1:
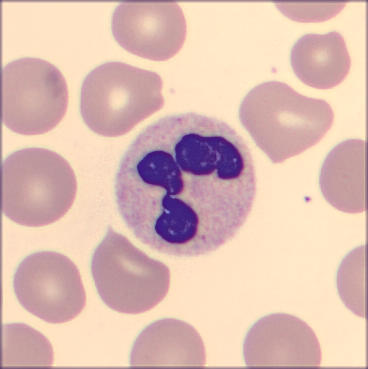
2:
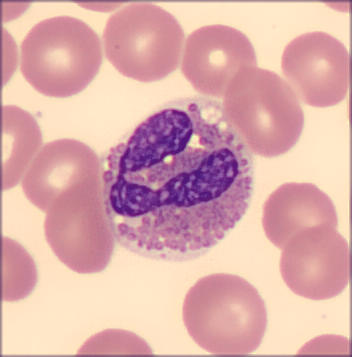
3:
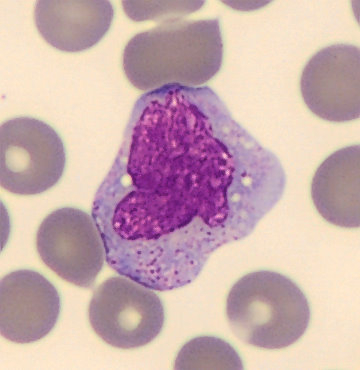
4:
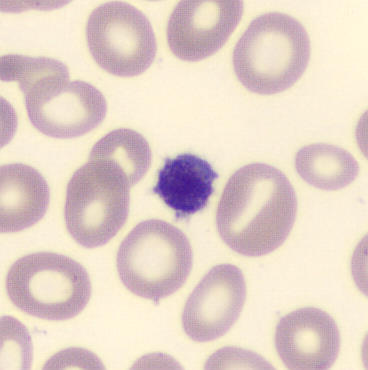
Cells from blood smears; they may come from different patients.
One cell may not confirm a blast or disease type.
1: neutrophil
2: eosinophil
3: monocyte
4: giant platelet